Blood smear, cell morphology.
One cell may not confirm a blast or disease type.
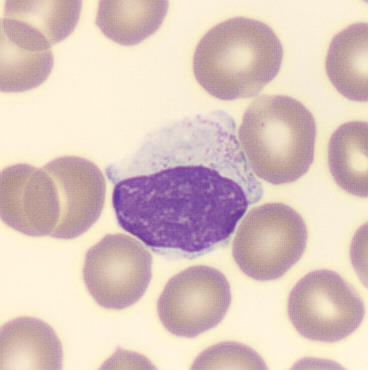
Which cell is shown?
Large granular lymphocyte.